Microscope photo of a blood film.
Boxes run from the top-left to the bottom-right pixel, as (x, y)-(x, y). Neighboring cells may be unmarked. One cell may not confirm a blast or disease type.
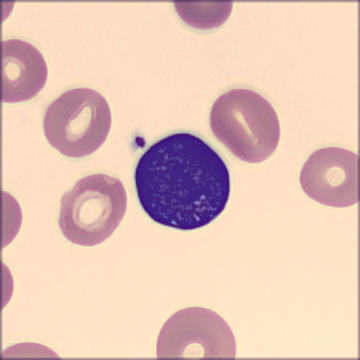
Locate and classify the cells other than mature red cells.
Lymphoblast: (133, 130)-(231, 231)